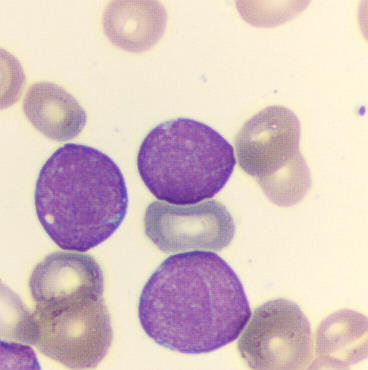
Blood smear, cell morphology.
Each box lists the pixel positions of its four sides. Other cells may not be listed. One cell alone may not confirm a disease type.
left=32, top=141, right=130, bottom=252: lymphoblast
left=135, top=116, right=236, bottom=204: lymphoblast
left=135, top=248, right=252, bottom=354: lymphoblast
3 cells are marked: lymphoblast (3).